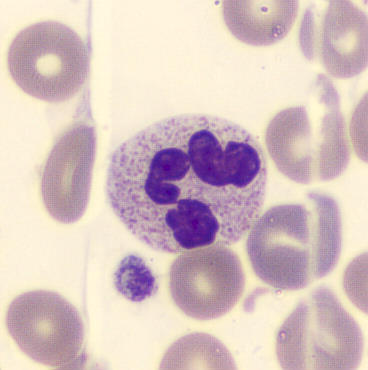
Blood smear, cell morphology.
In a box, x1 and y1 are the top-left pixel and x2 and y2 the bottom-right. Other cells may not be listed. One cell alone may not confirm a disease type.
Neutrophil: x1=104 y1=109 x2=270 y2=253